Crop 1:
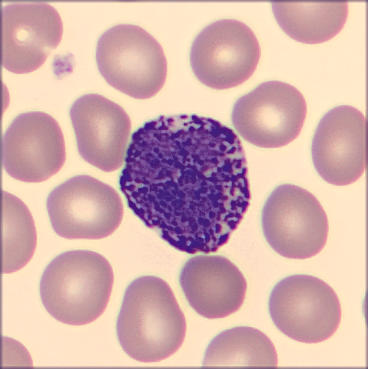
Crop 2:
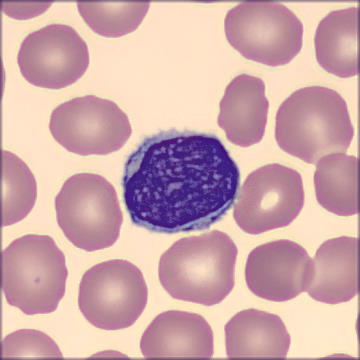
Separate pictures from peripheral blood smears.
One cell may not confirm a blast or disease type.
Crop 1: basophil
Crop 2: chronic lymphocytic leukemia cell